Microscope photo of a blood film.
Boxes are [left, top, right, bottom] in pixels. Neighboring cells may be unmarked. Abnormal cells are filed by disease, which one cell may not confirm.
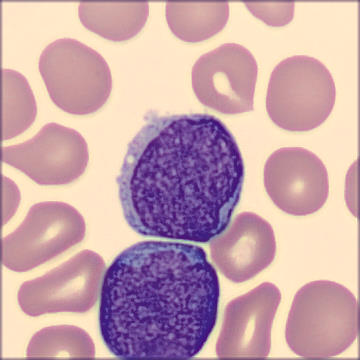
[97, 239, 221, 359]: undifferentiated blast
[116, 110, 247, 246]: undifferentiated blast